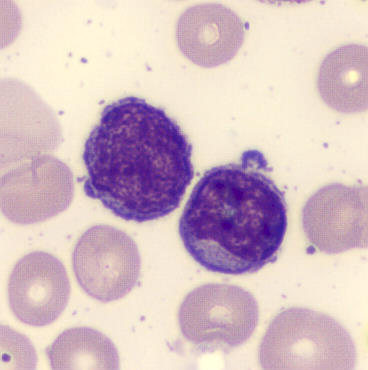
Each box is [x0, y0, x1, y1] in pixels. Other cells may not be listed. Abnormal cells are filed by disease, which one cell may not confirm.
Stained blood film.
[79, 93, 195, 224]: lymphoblast
[176, 148, 290, 277]: lymphoblast